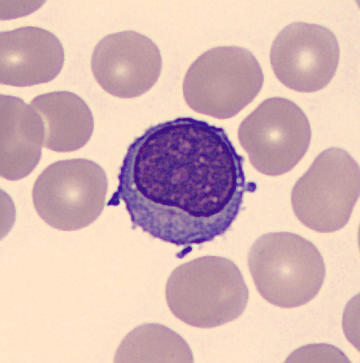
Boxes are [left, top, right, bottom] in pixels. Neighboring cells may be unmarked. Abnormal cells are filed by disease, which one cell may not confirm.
Blood smear, cell morphology.
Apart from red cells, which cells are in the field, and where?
Hyperbasophilic/activated lymphocyte: [118, 115, 246, 247]